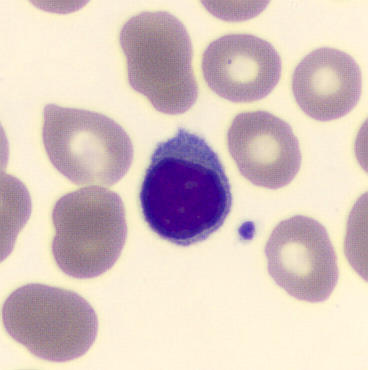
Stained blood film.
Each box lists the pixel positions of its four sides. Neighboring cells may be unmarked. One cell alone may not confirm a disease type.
Lymphocyte: left=137, top=126, right=233, bottom=247